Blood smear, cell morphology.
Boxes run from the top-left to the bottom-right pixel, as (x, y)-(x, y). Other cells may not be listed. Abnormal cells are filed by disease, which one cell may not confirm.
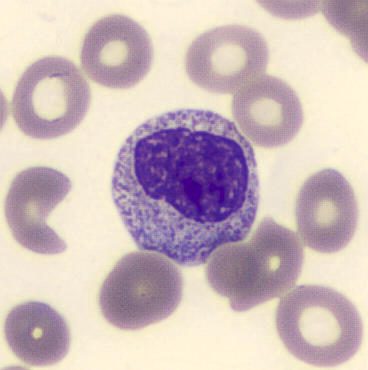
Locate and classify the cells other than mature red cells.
Myelocyte: (108, 106)-(262, 267)